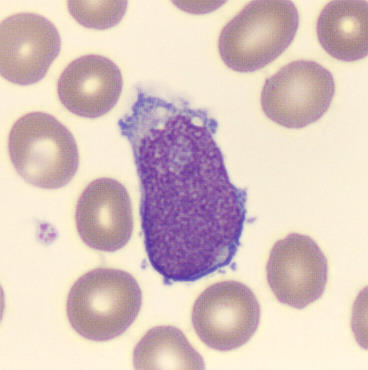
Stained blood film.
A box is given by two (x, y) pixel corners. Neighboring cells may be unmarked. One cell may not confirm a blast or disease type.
(115, 80)-(250, 287): undifferentiated blast